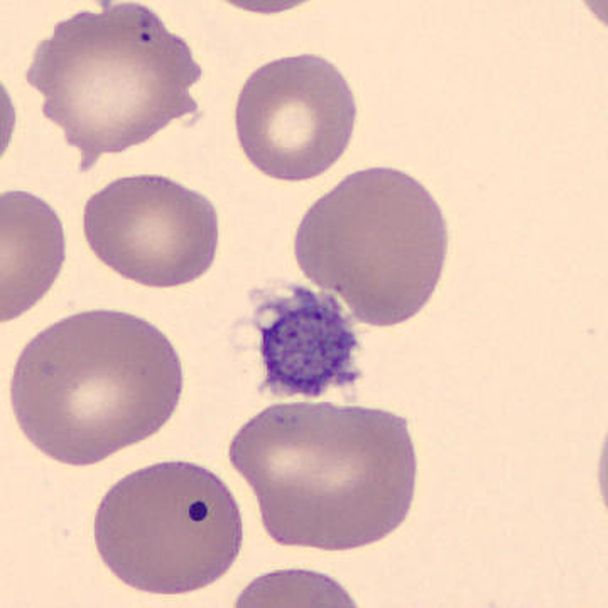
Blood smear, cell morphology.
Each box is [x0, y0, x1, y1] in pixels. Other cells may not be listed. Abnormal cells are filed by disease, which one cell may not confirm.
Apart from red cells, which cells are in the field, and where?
Giant platelet: [227, 293, 359, 413]